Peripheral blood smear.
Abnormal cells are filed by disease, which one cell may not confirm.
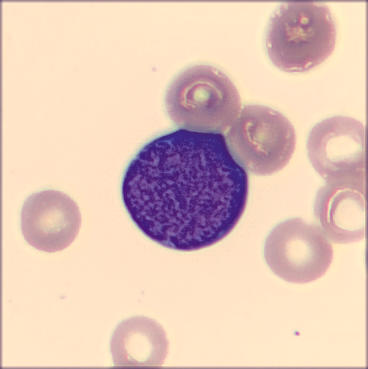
Lymphoblast.